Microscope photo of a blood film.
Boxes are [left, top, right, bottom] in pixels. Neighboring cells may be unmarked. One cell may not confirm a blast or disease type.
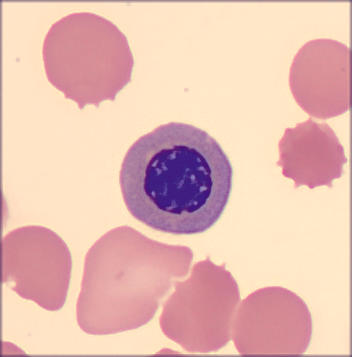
Erythroblast: [120, 120, 234, 236]